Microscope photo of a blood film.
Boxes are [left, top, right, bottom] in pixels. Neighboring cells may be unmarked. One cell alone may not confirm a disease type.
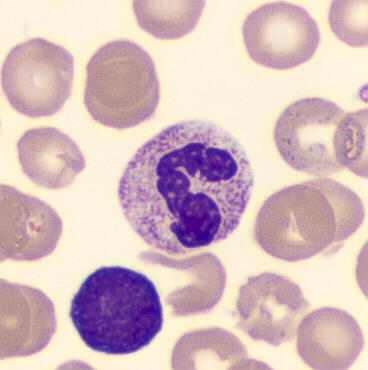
[115, 117, 256, 263]: neutrophil